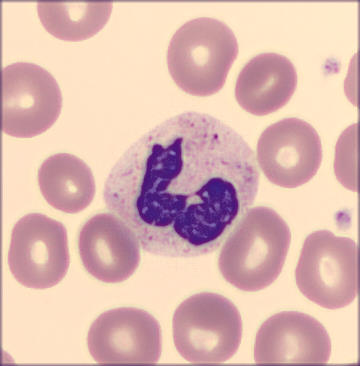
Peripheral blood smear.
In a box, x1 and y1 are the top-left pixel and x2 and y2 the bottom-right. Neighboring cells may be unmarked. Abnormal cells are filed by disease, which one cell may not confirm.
Neutrophil: x1=102 y1=110 x2=257 y2=260